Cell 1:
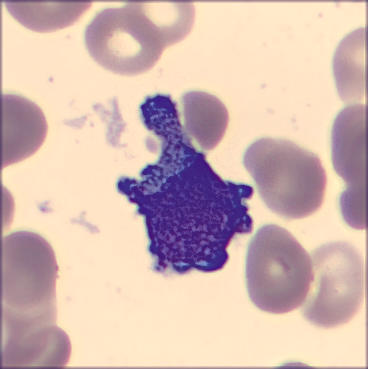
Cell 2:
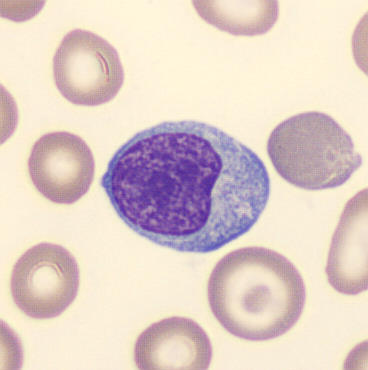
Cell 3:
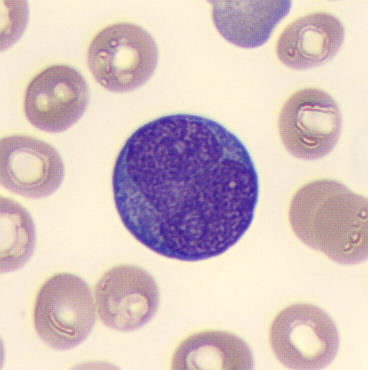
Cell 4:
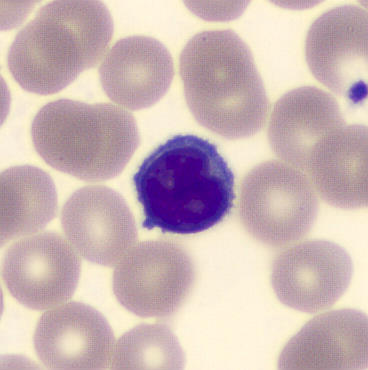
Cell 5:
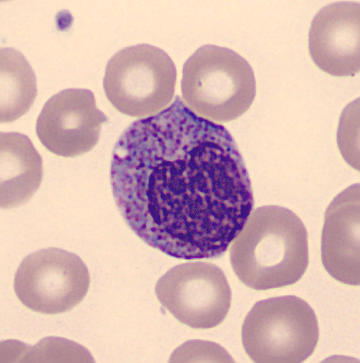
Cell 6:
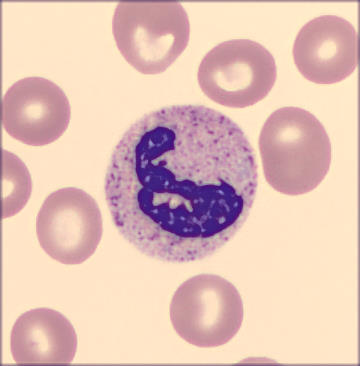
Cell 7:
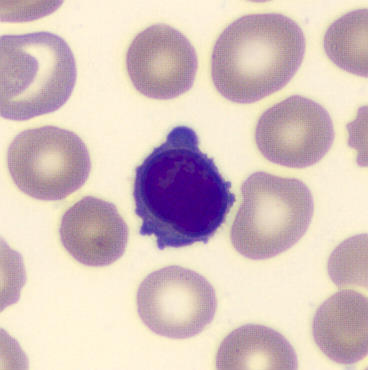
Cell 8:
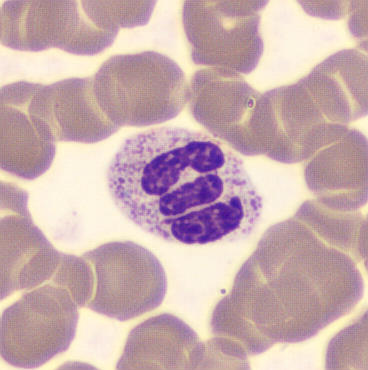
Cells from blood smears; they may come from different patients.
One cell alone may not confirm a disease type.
Cell 1: acute promyelocytic leukemia (AML-M3) cell
Cell 2: hyperbasophilic/activated lymphocyte
Cell 3: acute promyelocytic leukemia (AML-M3) cell
Cell 4: lymphocyte
Cell 5: myelocyte
Cell 6: neutrophil
Cell 7: lymphocyte
Cell 8: neutrophil